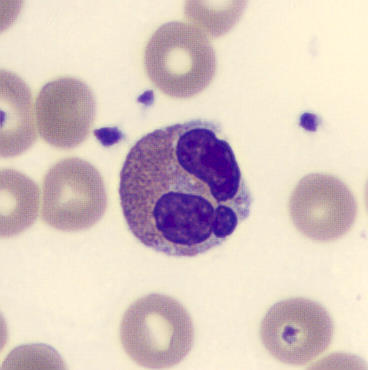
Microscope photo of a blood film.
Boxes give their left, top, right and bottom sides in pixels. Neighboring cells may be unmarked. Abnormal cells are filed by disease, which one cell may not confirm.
Eosinophil: left=115, top=117, right=254, bottom=261